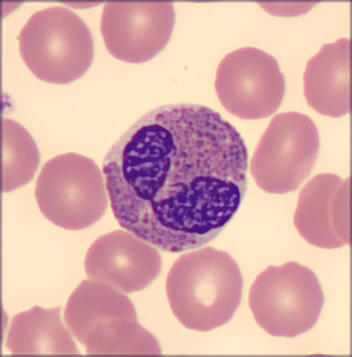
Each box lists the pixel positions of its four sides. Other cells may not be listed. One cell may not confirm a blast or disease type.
Stained blood film.
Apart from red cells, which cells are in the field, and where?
Eosinophil: left=101, top=100, right=249, bottom=252